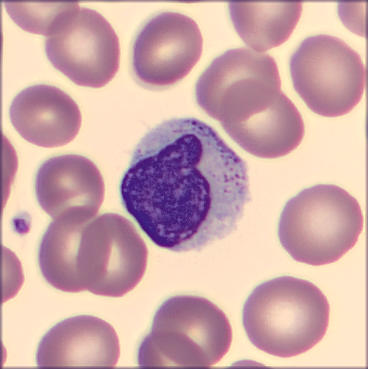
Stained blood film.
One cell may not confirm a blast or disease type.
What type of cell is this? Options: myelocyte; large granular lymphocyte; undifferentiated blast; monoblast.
This is a large granular lymphocyte.